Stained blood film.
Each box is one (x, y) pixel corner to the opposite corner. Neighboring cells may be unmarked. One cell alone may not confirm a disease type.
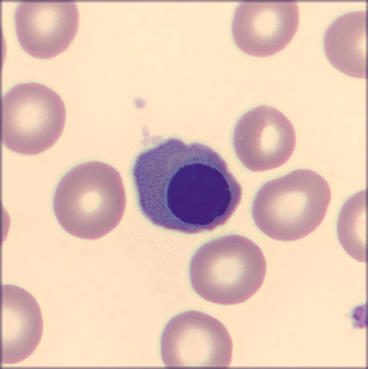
(131, 136) to (241, 235): erythroblast